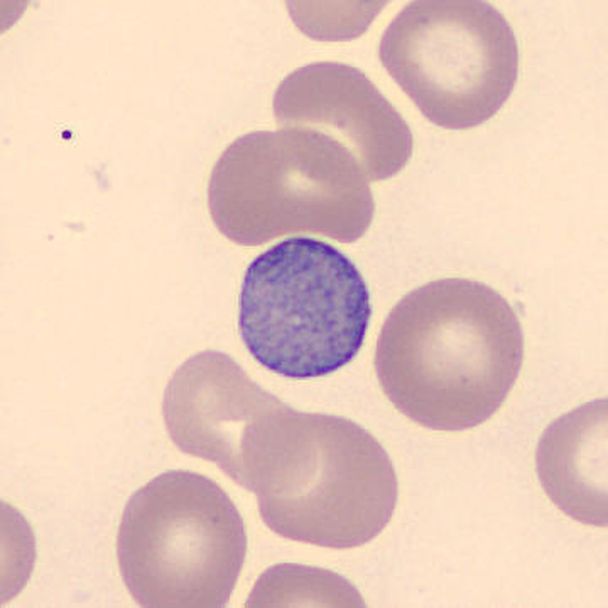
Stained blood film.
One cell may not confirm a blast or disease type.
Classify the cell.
The cell is a promyelocyte.